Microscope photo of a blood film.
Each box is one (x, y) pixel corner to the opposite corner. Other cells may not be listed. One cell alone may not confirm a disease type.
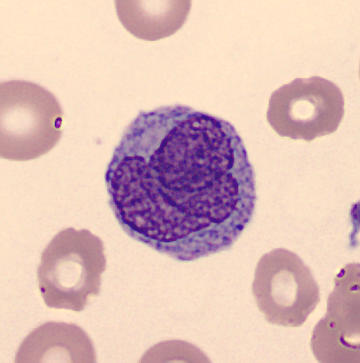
(103, 102) to (258, 262): monoblast